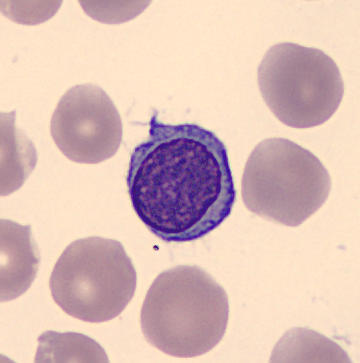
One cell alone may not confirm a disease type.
Peripheral blood smear.
Chronic lymphocytic leukemia cell.